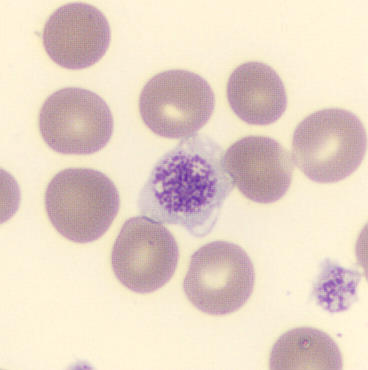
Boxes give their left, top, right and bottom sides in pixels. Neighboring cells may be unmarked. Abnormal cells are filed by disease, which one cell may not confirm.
Microscope photo of a blood film.
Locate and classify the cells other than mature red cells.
Giant platelet: left=137, top=135, right=233, bottom=238